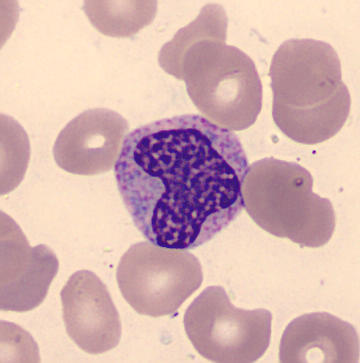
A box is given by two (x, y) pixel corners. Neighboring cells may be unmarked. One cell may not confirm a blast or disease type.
Microscope photo of a blood film.
(112, 111)-(251, 253): metamyelocyte